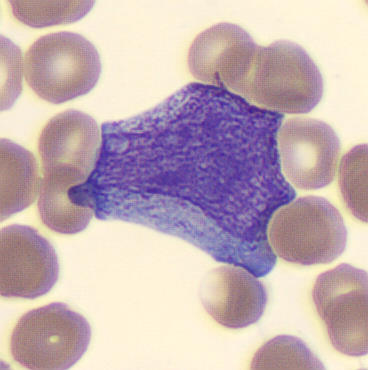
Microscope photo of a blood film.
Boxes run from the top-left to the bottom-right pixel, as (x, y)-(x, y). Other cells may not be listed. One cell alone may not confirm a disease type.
Myeloblast: (77, 78)-(292, 276)